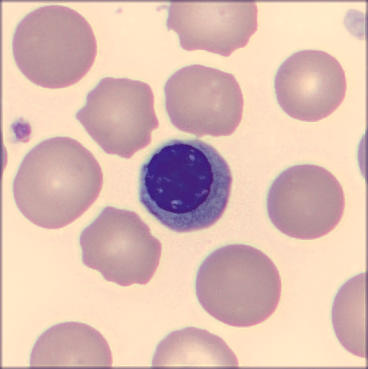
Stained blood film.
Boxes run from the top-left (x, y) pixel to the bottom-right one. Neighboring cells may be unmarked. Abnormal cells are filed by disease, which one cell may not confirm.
Erythroblast: (136, 136) to (233, 233)